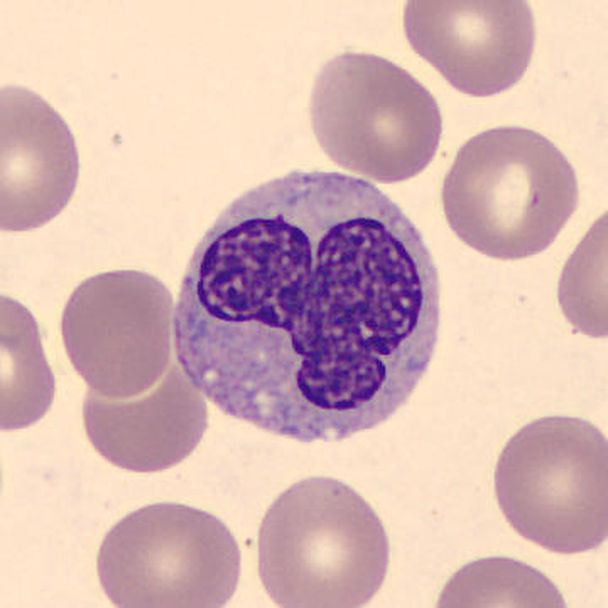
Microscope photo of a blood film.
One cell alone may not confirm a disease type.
This is a monocyte.